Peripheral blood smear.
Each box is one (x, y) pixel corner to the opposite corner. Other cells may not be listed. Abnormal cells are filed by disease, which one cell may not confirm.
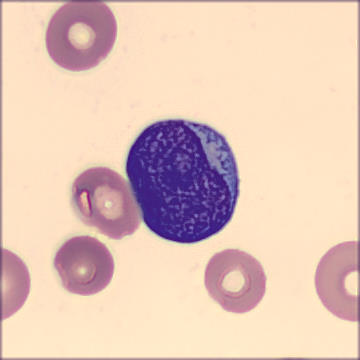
Lymphoblast: (124, 115) to (242, 244)